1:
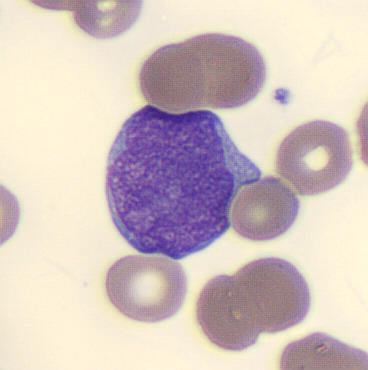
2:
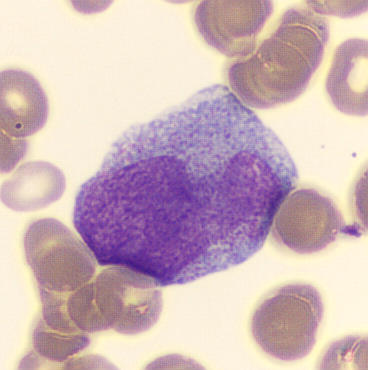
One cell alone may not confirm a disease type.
Cells from blood smears; they may come from different patients.
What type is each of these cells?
1: myeloblast
2: acute promyelocytic leukemia (AML-M3) cell